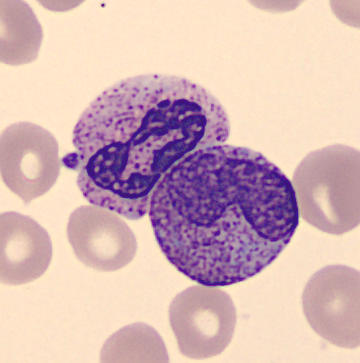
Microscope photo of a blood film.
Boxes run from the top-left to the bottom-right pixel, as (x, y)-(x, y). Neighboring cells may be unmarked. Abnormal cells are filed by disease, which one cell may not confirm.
Metamyelocyte: (149, 142)-(299, 291)